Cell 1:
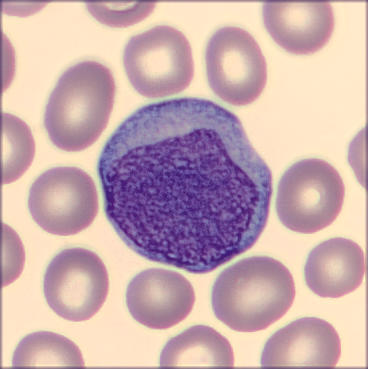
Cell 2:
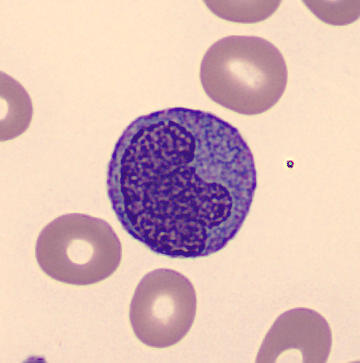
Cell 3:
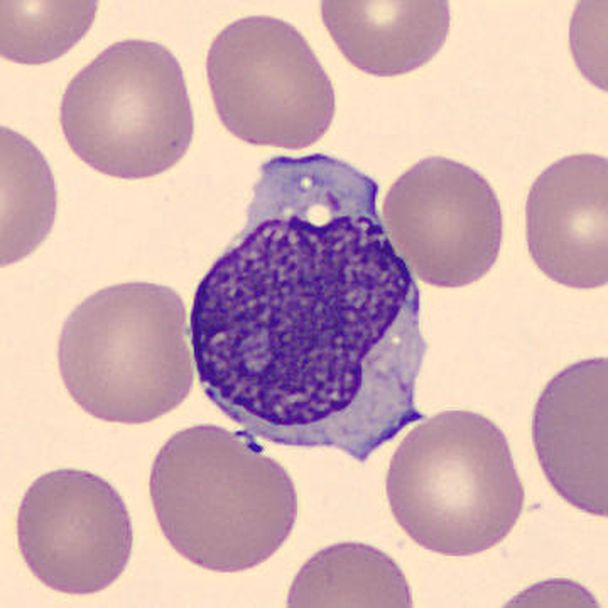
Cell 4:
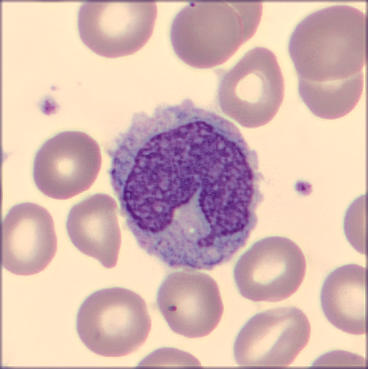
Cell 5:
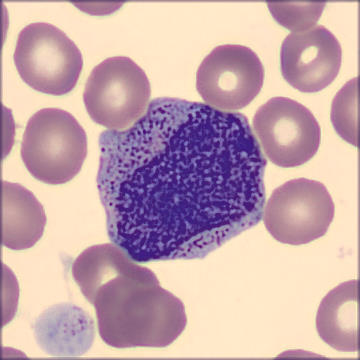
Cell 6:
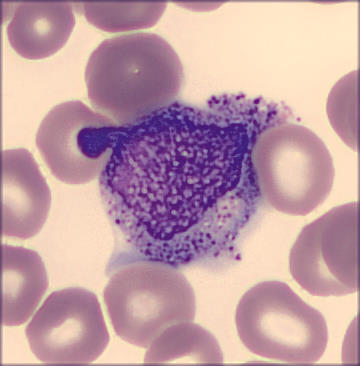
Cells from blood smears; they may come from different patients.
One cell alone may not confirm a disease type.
Cell 1: monoblast
Cell 2: monoblast
Cell 3: hyperbasophilic/activated lymphocyte
Cell 4: monocyte
Cell 5: acute promyelocytic leukemia (AML-M3) cell
Cell 6: myelocyte